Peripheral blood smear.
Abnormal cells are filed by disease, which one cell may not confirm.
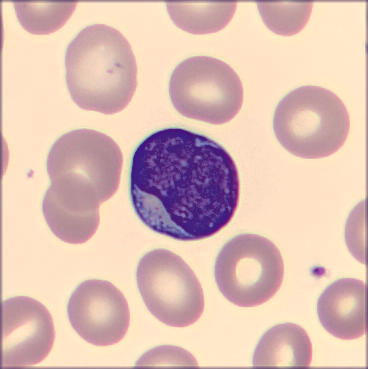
Classified as a chronic lymphocytic leukemia cell.